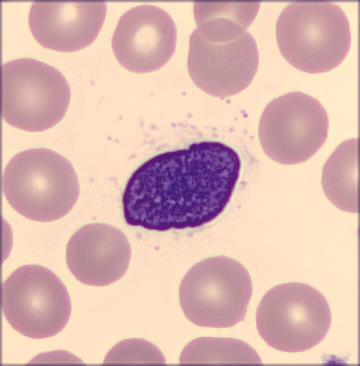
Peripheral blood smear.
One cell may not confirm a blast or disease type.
Classified as a lysed cell.